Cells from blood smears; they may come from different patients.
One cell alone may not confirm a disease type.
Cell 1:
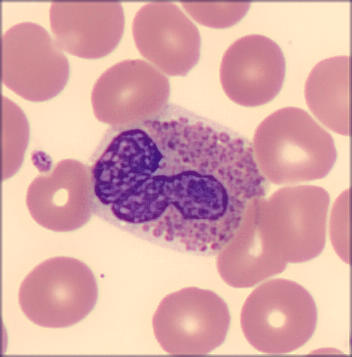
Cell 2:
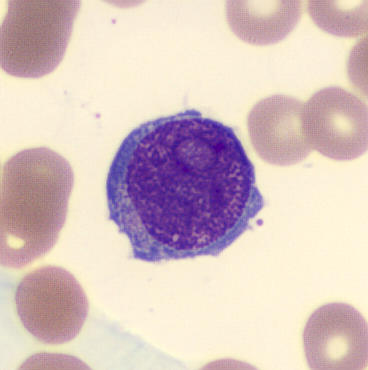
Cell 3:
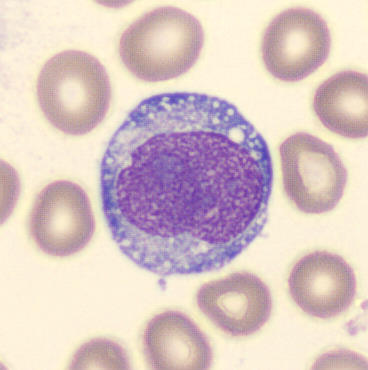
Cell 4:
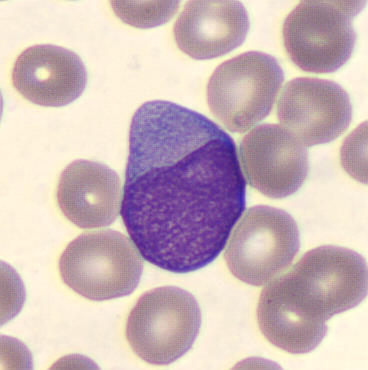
Cell 1: eosinophil
Cell 2: monoblast
Cell 3: monoblast
Cell 4: myeloblast